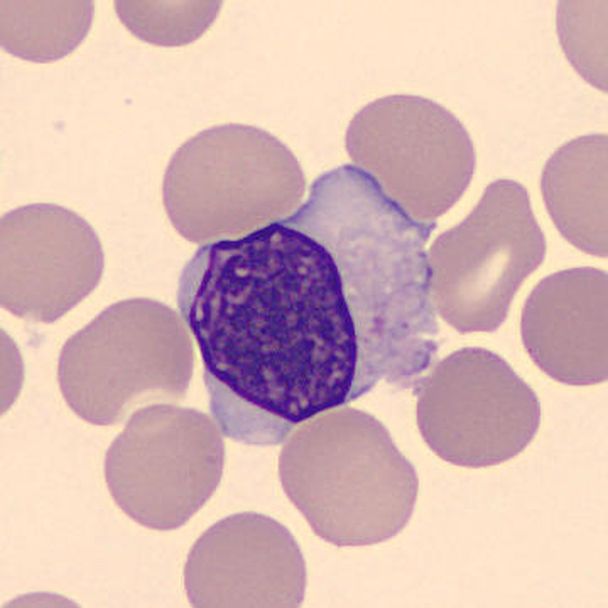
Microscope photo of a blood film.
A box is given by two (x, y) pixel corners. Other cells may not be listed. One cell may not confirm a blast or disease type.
Marginal zone lymphoma cell: (177, 168)-(440, 450)